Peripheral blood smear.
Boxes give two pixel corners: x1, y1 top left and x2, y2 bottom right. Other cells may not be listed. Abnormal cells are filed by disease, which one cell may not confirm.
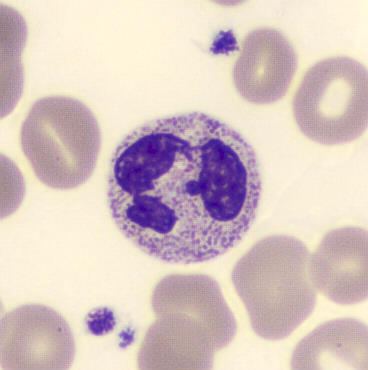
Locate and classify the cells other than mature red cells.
Neutrophil: x1=105 y1=108 x2=263 y2=266